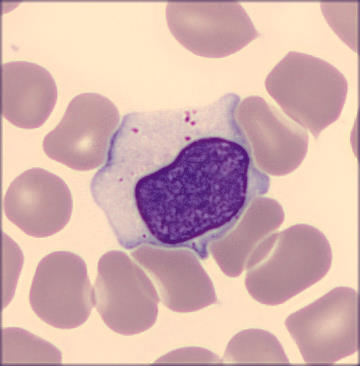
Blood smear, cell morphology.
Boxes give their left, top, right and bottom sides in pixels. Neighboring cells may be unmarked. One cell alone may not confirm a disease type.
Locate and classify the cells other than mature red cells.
Large granular lymphocyte: left=89, top=100, right=250, bottom=248